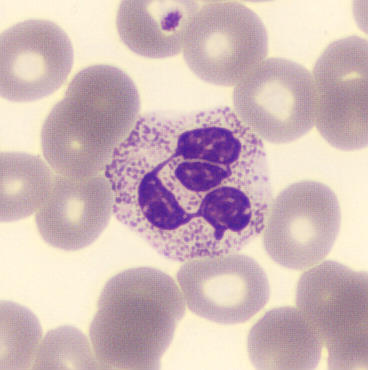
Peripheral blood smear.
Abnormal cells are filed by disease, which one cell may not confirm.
Cell type: neutrophil.